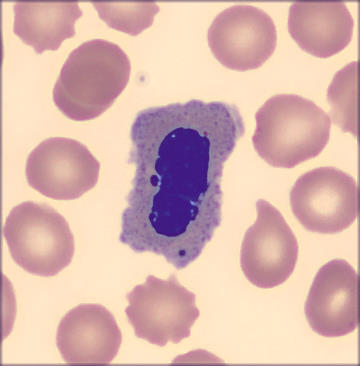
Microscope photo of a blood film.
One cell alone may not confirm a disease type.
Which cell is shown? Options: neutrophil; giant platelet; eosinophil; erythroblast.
Erythroblast.